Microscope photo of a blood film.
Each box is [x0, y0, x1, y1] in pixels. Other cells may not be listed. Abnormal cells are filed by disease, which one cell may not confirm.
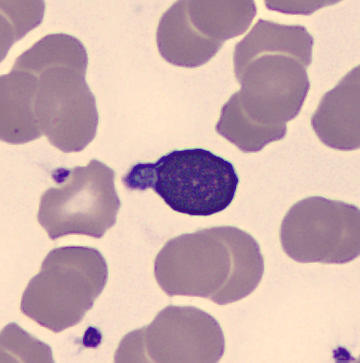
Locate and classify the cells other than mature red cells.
Sézary cell: [122, 135, 233, 215]